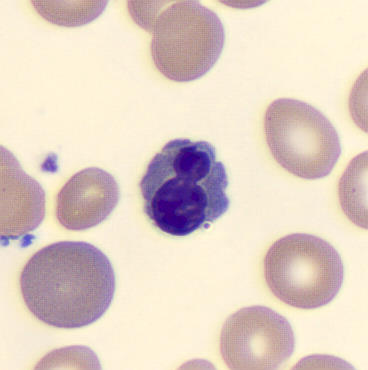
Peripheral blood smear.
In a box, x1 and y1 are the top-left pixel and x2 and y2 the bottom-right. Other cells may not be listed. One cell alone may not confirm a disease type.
x1=138 y1=134 x2=233 y2=239: erythroblast